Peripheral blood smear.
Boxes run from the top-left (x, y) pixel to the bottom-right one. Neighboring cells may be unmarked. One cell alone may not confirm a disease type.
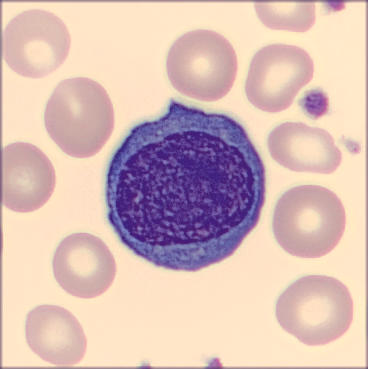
Hyperbasophilic/activated lymphocyte: (101, 100) to (267, 273)